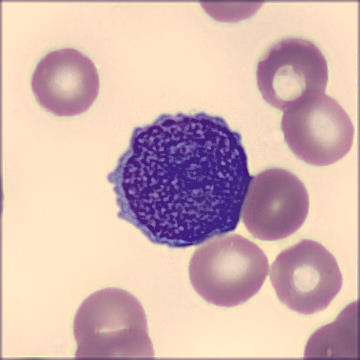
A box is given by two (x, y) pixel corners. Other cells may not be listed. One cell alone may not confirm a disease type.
Microscope photo of a blood film.
(108, 107)-(254, 249): undifferentiated blast